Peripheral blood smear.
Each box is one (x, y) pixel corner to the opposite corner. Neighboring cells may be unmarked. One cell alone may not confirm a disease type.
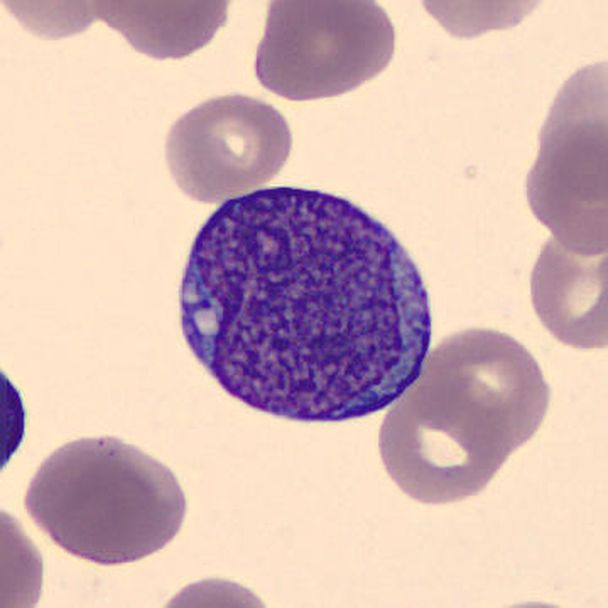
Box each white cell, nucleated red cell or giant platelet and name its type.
Myeloblast: (175, 184) to (435, 427)